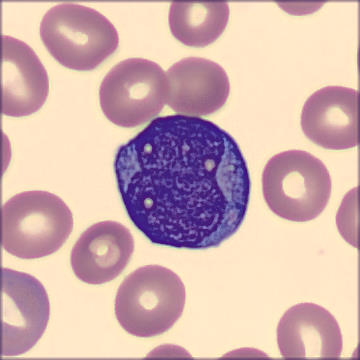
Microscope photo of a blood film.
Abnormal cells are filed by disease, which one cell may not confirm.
Classified as an acute promyelocytic leukemia (AML-M3) cell.